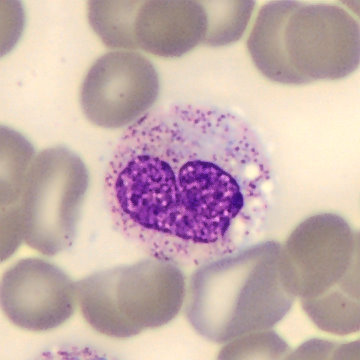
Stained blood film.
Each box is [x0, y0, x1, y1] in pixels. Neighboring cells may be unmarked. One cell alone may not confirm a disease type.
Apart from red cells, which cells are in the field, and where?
Metamyelocyte: [100, 98, 276, 271]